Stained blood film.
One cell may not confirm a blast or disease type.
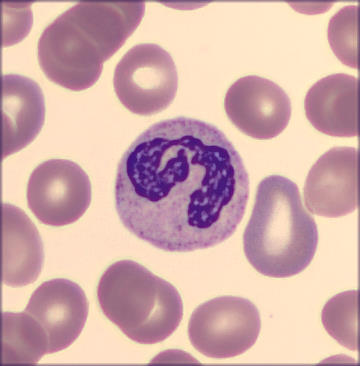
Classified as a neutrophil.